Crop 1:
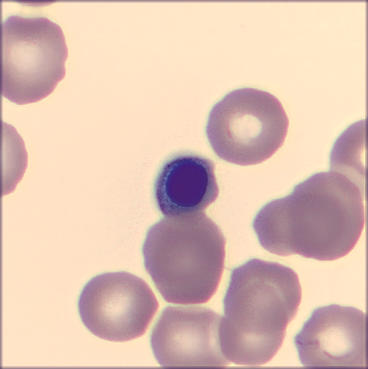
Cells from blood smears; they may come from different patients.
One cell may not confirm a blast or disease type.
Erythroblast.
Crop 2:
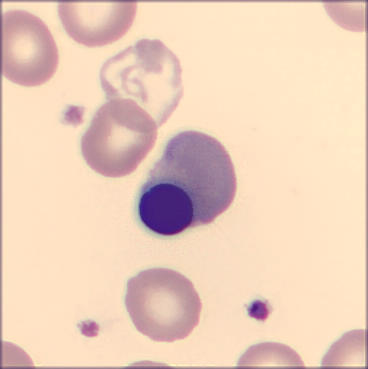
Erythroblast.